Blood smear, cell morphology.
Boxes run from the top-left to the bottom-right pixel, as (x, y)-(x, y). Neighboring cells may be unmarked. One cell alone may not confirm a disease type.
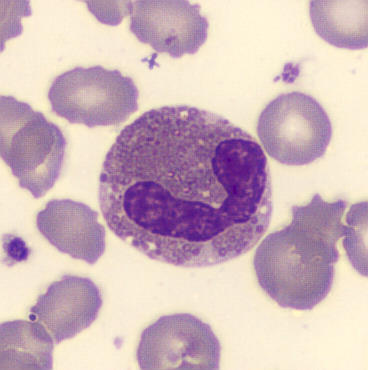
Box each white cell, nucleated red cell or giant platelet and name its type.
Eosinophil: (94, 101)-(276, 272)